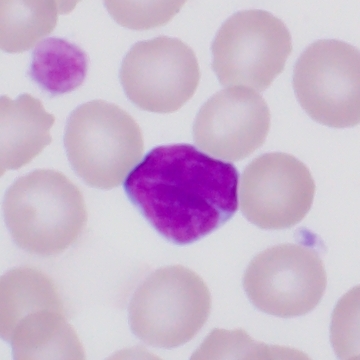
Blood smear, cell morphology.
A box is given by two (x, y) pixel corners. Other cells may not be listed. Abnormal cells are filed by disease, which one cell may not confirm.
Follicular lymphoma cell: (125, 139)-(239, 245)